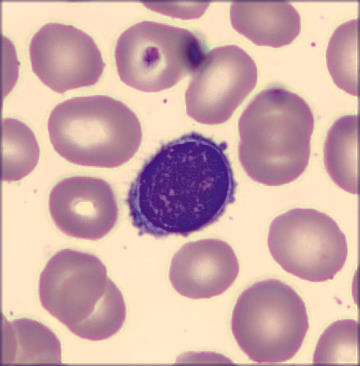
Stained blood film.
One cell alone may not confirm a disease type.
Cell type: large granular lymphocyte.